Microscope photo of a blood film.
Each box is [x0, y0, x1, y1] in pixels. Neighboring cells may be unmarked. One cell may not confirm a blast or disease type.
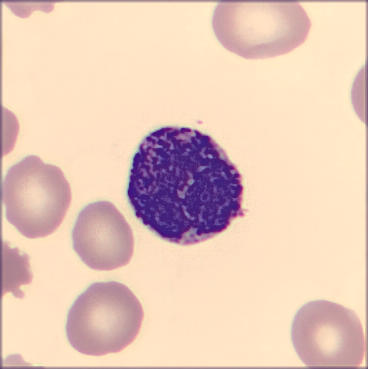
Basophil: [125, 123, 244, 247]